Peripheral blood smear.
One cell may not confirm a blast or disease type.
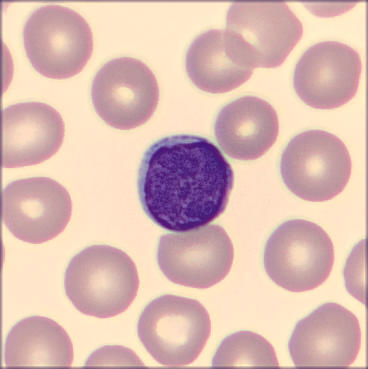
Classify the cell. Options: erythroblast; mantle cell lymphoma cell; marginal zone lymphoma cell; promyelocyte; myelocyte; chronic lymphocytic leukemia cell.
This is a chronic lymphocytic leukemia cell.